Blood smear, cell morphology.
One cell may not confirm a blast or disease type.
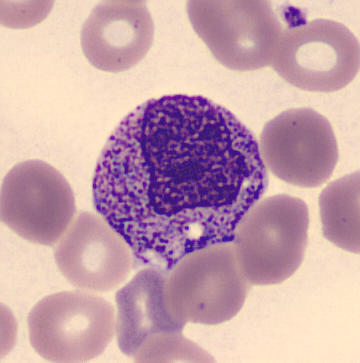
Classified as a metamyelocyte.